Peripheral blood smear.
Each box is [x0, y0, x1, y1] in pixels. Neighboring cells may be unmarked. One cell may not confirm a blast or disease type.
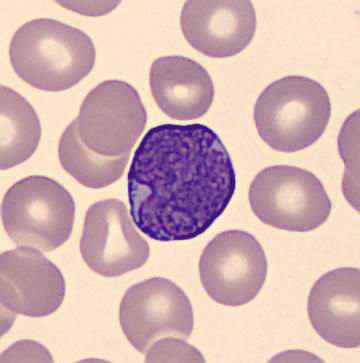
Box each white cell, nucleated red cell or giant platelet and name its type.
Lymphoblast: [125, 121, 237, 242]